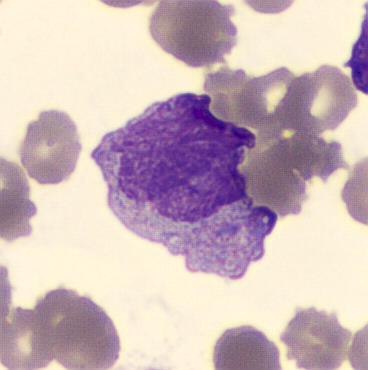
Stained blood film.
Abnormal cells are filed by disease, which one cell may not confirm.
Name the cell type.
Acute promyelocytic leukemia (AML-M3) cell.